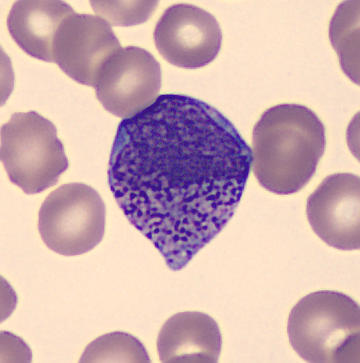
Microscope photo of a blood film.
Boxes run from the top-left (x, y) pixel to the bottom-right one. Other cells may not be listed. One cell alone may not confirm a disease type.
(103, 91) to (253, 273): acute promyelocytic leukemia (AML-M3) cell